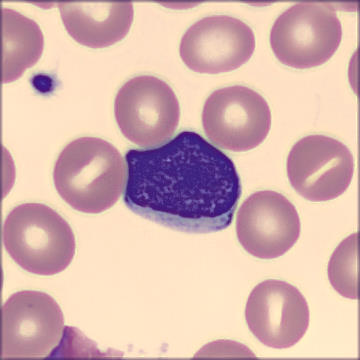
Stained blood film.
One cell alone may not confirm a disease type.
Chronic lymphocytic leukemia cell.